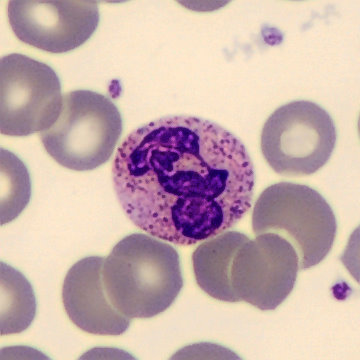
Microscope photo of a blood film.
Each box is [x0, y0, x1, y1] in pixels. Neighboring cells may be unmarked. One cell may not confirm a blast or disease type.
Neutrophil: [110, 112, 256, 249]